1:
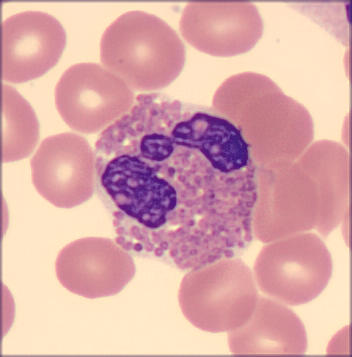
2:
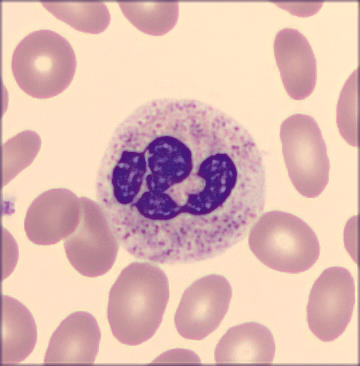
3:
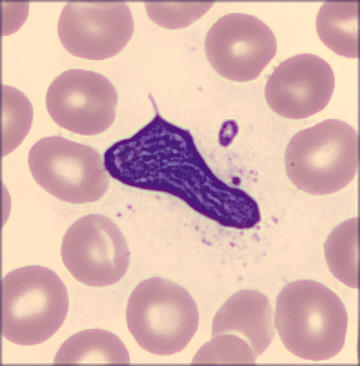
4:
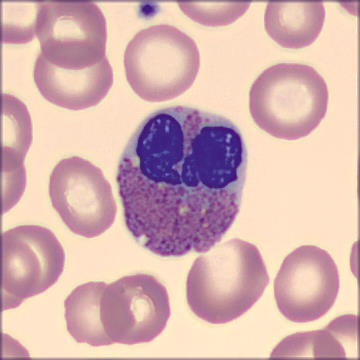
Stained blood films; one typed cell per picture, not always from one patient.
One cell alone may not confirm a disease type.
1: eosinophil
2: neutrophil
3: lysed cell
4: eosinophil